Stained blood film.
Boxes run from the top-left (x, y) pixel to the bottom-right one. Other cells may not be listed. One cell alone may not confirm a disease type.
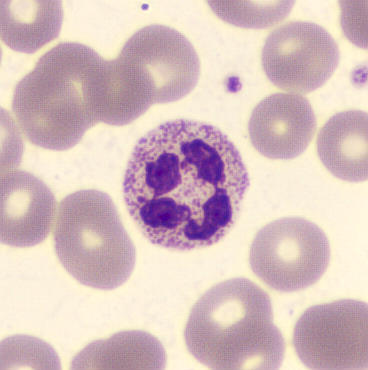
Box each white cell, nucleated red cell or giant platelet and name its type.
Neutrophil: (122, 116) to (251, 252)